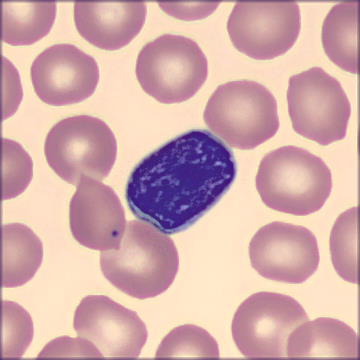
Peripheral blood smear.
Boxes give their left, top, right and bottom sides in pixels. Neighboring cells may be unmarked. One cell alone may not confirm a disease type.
left=125, top=128, right=237, bottom=235: chronic lymphocytic leukemia cell